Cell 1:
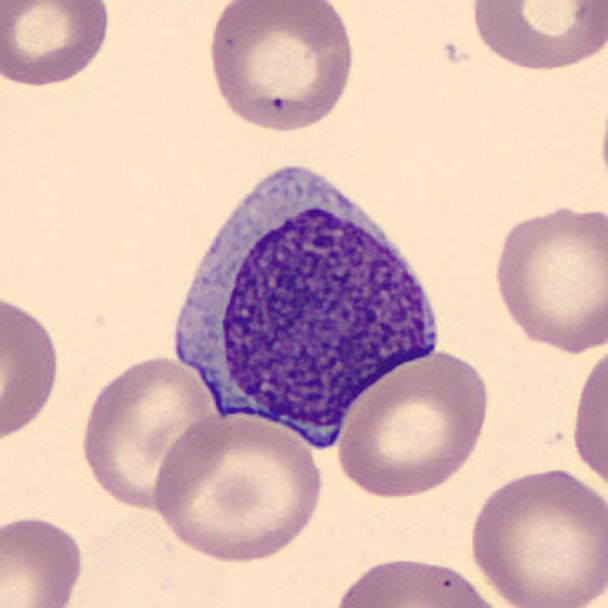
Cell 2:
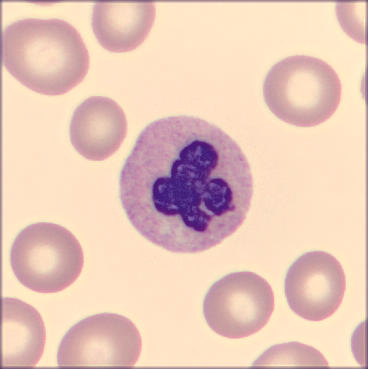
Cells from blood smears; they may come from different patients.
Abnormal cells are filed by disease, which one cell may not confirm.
Cell 1: myeloblast
Cell 2: neutrophil